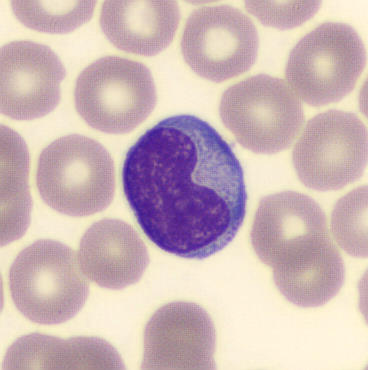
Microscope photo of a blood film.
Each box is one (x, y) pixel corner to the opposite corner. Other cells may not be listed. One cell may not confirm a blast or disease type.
Hyperbasophilic/activated lymphocyte: (120, 111) to (251, 261)